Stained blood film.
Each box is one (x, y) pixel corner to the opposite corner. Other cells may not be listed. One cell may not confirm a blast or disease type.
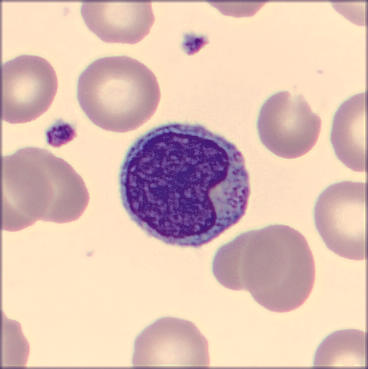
(118, 118) to (250, 249): large granular lymphocyte